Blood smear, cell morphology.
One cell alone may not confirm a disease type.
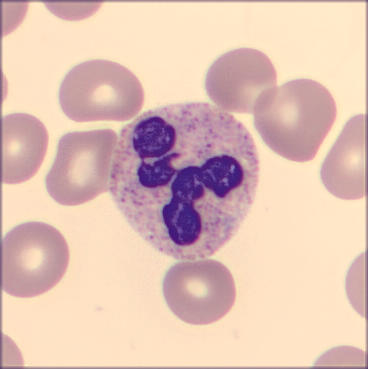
The cell is a neutrophil.